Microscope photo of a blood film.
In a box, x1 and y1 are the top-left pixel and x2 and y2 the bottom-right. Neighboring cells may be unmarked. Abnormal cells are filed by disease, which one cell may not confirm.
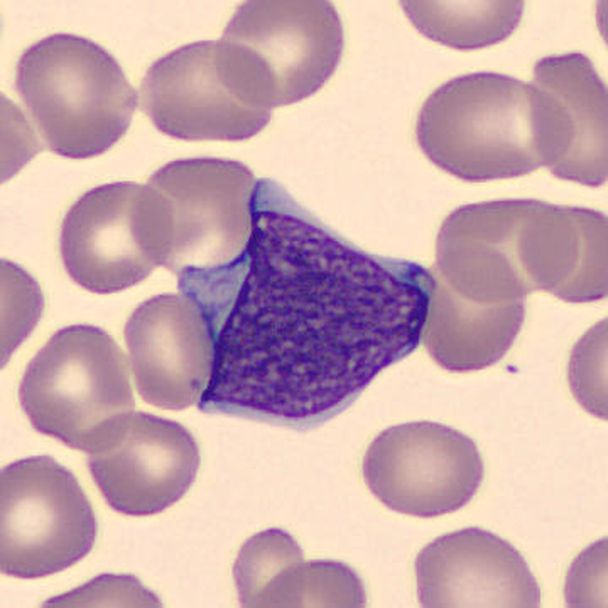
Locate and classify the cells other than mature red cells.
Myeloblast: x1=175 y1=182 x2=435 y2=430